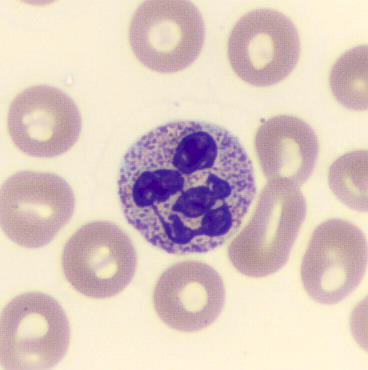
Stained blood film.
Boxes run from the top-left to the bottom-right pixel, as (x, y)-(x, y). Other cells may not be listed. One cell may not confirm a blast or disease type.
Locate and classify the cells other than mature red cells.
Neutrophil: (115, 117)-(258, 259)